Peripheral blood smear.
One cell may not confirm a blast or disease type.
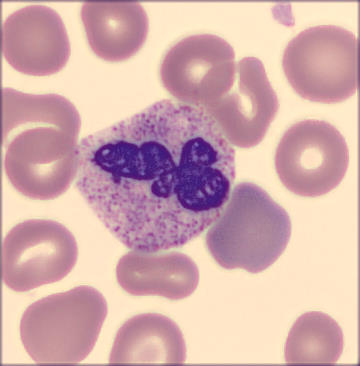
Neutrophil.